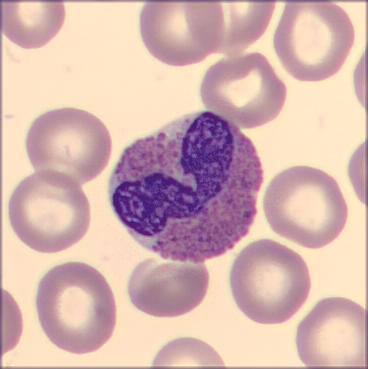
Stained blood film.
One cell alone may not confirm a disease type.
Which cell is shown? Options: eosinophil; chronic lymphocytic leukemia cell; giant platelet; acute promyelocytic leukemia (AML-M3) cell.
Eosinophil.